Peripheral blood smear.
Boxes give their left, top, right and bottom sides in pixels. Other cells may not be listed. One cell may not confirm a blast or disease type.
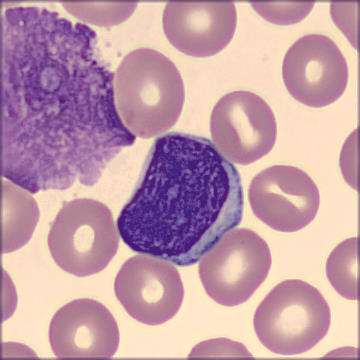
left=0, top=14, right=127, bottom=173: lysed cell
left=116, top=131, right=244, bottom=268: chronic lymphocytic leukemia cell